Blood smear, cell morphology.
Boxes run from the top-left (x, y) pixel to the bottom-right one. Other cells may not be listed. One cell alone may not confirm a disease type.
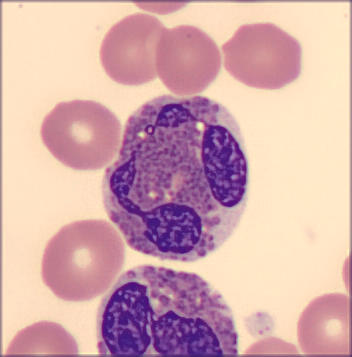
Eosinophil: (95, 261) to (239, 356)
Eosinophil: (100, 95) to (252, 264)